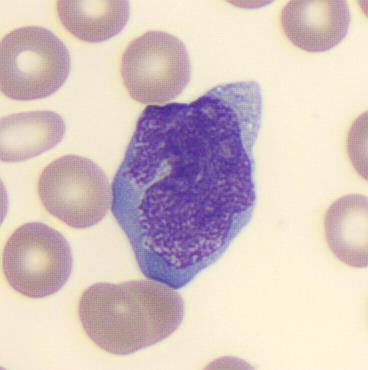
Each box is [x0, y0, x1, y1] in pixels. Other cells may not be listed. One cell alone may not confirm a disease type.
Blood smear, cell morphology.
[105, 78, 267, 293]: undifferentiated blast